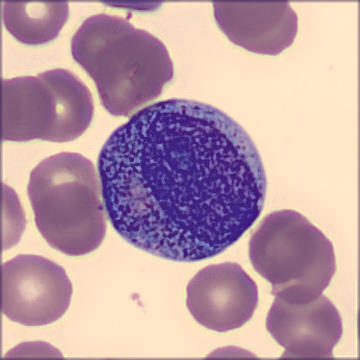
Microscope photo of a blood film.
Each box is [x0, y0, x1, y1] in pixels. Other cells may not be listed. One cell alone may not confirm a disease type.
Acute promyelocytic leukemia (AML-M3) cell: [94, 96, 269, 264]